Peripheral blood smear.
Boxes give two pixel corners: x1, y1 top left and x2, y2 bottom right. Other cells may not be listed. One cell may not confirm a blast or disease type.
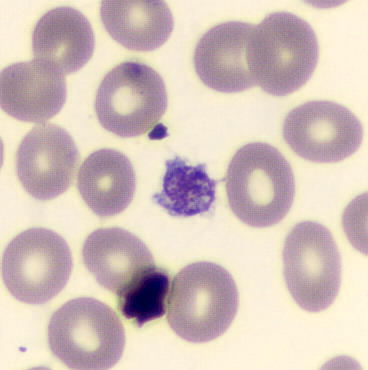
Giant platelet: x1=151 y1=155 x2=219 y2=220